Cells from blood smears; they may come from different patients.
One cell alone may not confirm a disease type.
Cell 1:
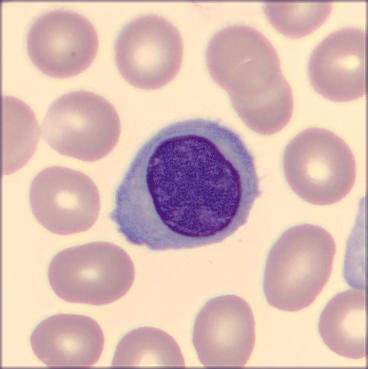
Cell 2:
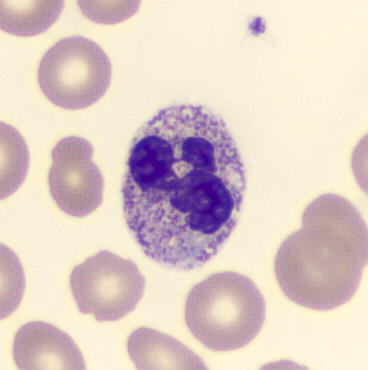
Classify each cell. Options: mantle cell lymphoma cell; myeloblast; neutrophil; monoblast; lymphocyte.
Cell 1: lymphocyte
Cell 2: neutrophil